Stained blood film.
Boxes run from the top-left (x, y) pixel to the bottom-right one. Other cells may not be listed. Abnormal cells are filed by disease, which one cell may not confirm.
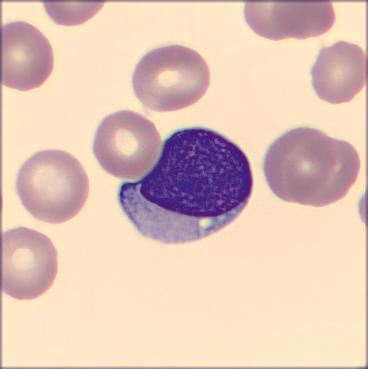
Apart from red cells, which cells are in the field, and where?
Lymphocyte: (117, 123) to (255, 246)